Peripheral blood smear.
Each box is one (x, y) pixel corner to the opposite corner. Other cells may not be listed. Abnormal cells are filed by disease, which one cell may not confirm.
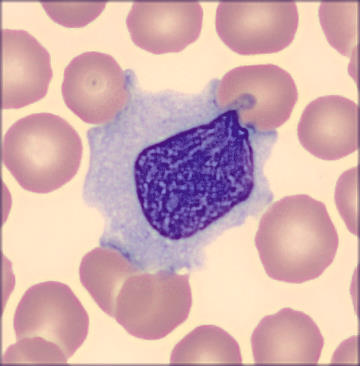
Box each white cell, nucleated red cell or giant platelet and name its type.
Marginal zone lymphoma cell: (82, 85) to (271, 276)